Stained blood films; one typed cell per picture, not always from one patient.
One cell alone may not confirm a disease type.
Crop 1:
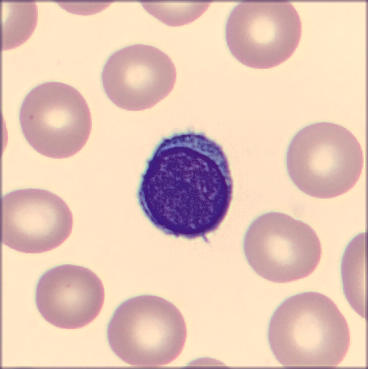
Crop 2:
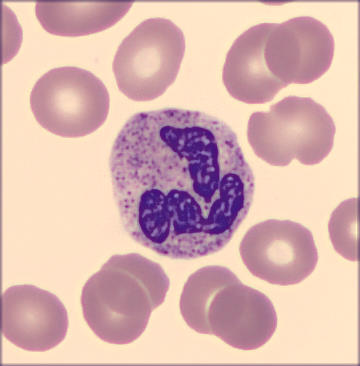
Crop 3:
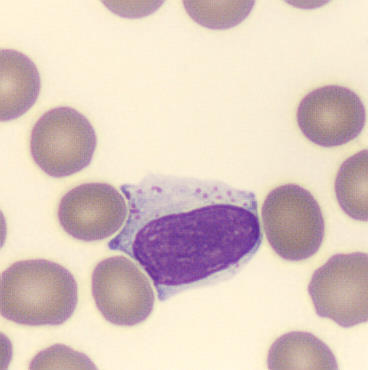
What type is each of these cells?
Crop 1: chronic lymphocytic leukemia cell
Crop 2: neutrophil
Crop 3: large granular lymphocyte